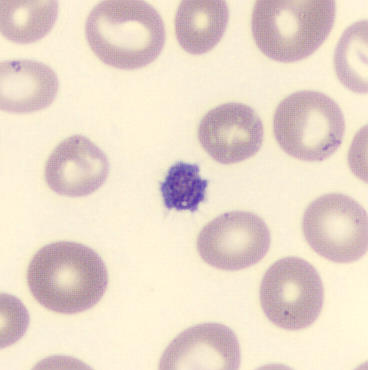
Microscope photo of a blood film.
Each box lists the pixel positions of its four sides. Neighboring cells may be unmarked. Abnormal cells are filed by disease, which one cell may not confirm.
left=151, top=152, right=209, bottom=219: giant platelet